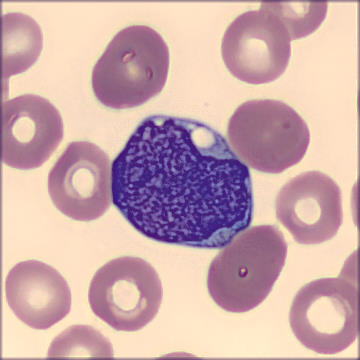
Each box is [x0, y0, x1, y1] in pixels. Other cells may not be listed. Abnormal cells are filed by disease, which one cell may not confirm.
Blood smear, cell morphology.
Myeloblast: [108, 113, 255, 252]